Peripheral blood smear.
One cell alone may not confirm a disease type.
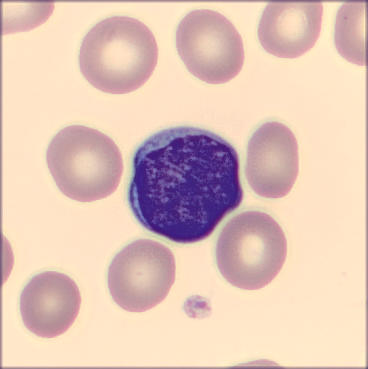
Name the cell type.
The cell is a chronic lymphocytic leukemia cell.